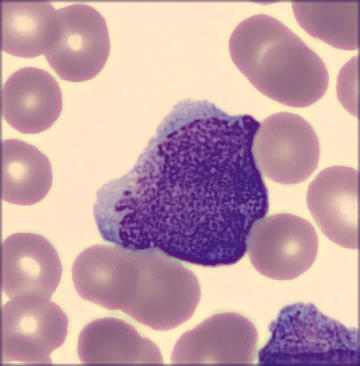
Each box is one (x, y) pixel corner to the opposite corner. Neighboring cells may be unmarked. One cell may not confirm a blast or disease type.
Blood smear, cell morphology.
(93, 99) to (271, 269): acute promyelocytic leukemia (AML-M3) cell